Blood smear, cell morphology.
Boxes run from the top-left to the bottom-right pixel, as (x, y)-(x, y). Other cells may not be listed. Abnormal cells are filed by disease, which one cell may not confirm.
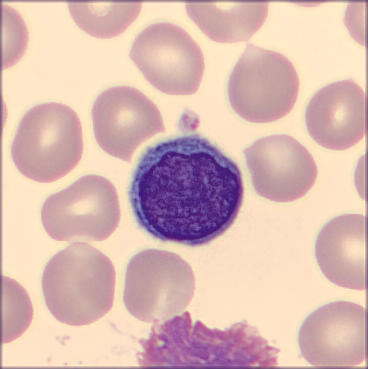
(112, 302)-(284, 369): lysed cell
(127, 134)-(243, 246): chronic lymphocytic leukemia cell